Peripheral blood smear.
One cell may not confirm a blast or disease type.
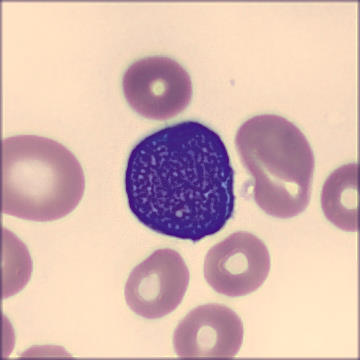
Classified as an undifferentiated blast.